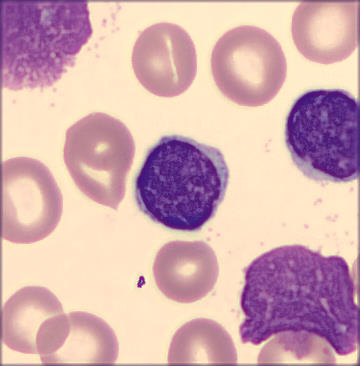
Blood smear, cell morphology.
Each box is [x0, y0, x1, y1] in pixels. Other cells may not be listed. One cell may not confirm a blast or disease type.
4 cells are marked: lysed cell (2) and chronic lymphocytic leukemia cell (2).
[0, 0, 95, 88]: lysed cell
[132, 132, 230, 233]: chronic lymphocytic leukemia cell
[242, 239, 358, 343]: lysed cell
[281, 85, 359, 184]: chronic lymphocytic leukemia cell